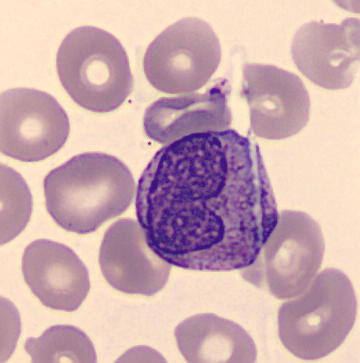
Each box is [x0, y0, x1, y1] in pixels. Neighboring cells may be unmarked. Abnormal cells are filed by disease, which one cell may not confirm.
Blood smear, cell morphology.
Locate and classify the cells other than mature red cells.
Metamyelocyte: [133, 125, 273, 273]